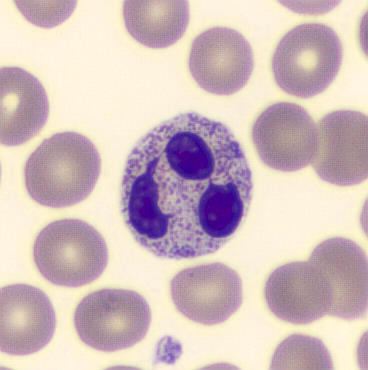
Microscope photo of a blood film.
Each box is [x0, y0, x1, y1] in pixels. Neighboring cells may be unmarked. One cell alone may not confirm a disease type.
[116, 107, 256, 261]: neutrophil